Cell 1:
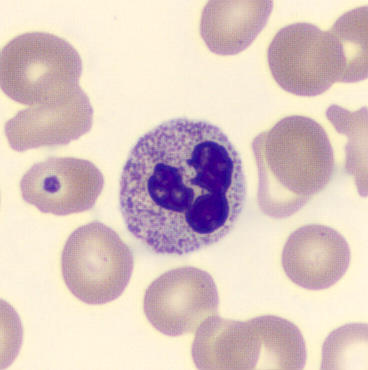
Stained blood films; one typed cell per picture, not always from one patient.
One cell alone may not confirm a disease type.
Neutrophil.
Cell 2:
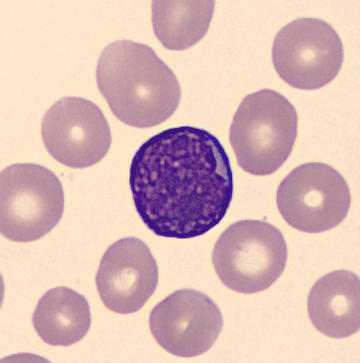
Lymphoblast.